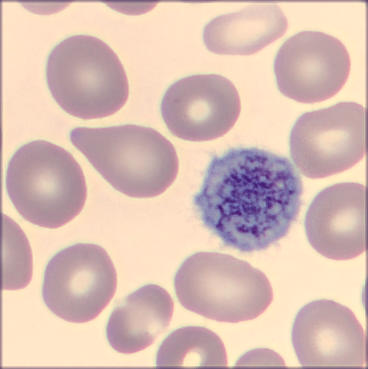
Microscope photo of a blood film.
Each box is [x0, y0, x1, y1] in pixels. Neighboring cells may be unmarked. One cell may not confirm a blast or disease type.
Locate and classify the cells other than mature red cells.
Giant platelet: [192, 142, 302, 253]